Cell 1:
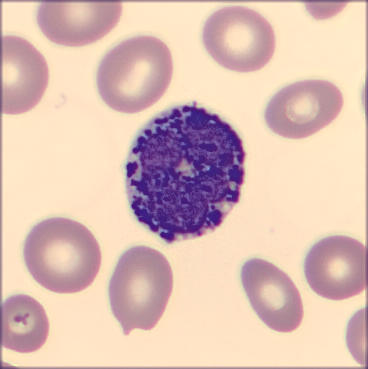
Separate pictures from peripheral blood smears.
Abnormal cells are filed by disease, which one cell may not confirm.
Basophil.
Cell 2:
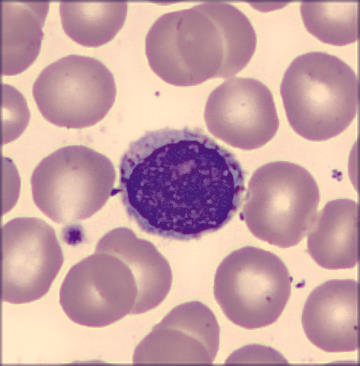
Large granular lymphocyte.